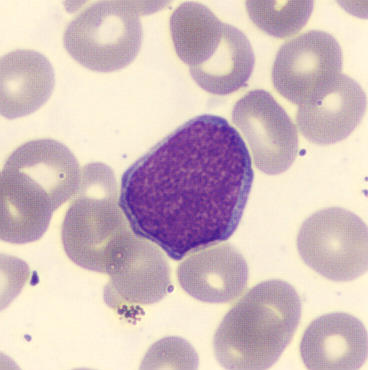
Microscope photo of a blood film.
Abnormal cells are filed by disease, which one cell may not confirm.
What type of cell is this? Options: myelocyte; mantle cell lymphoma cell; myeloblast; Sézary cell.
Myeloblast.